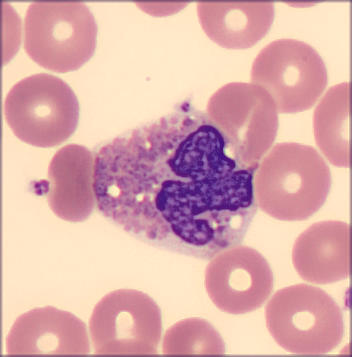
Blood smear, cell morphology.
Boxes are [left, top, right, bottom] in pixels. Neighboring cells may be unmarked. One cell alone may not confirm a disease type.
Eosinophil: [91, 104, 256, 261]